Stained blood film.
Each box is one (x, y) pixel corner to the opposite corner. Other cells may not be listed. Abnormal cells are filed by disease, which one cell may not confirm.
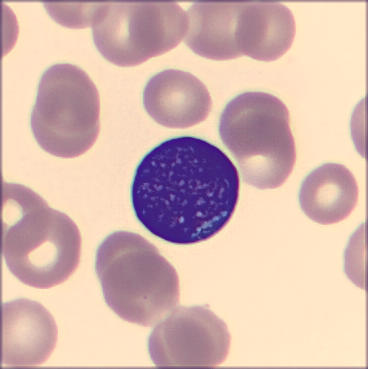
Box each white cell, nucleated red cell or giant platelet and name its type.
Lymphoblast: (128, 134) to (240, 245)